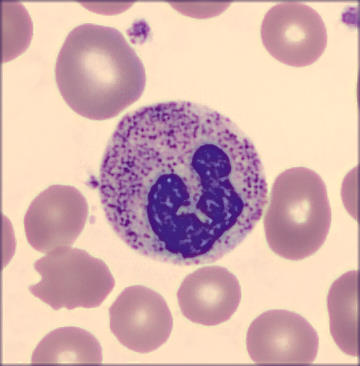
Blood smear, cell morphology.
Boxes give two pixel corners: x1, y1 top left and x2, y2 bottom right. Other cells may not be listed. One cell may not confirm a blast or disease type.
x1=96 y1=98 x2=268 y2=269: neutrophil